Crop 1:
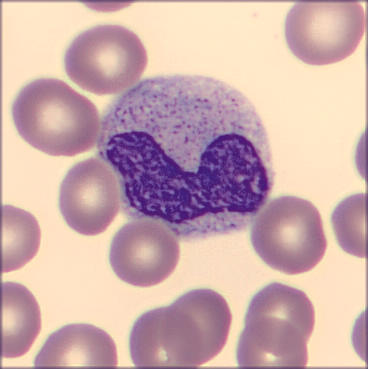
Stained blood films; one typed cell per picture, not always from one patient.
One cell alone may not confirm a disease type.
Monocyte.
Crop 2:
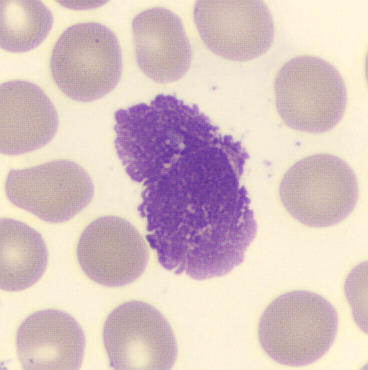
Lysed cell.
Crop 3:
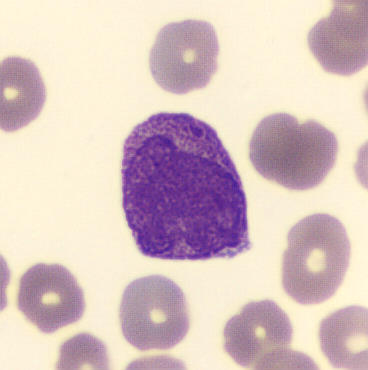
Acute promyelocytic leukemia (AML-M3) cell.